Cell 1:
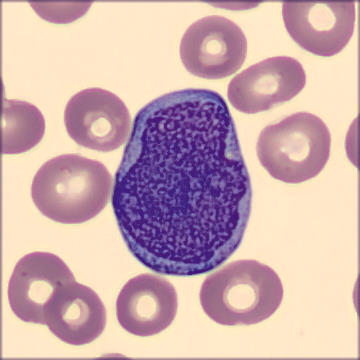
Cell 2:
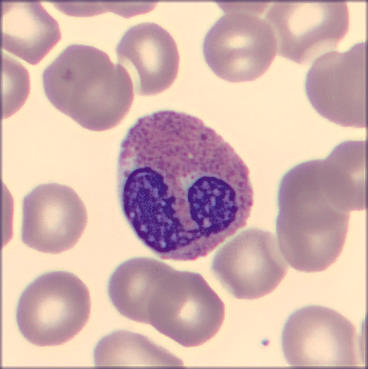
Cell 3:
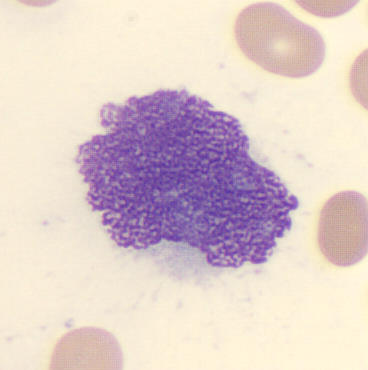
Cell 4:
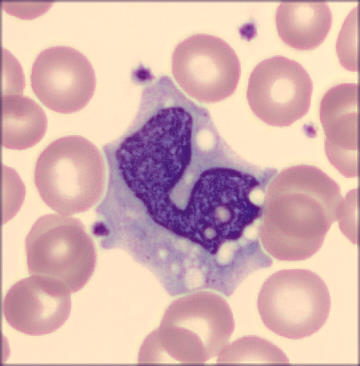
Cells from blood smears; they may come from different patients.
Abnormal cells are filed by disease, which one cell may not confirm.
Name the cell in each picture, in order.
Cell 1: acute promyelocytic leukemia (AML-M3) cell
Cell 2: eosinophil
Cell 3: lysed cell
Cell 4: monocyte